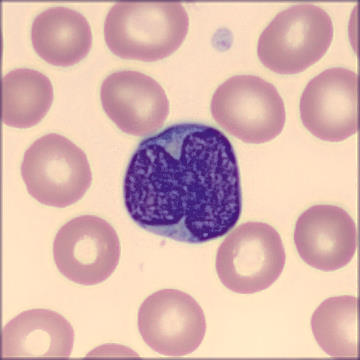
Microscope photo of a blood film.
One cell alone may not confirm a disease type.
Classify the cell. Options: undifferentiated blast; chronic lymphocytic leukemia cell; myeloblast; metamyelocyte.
Undifferentiated blast.